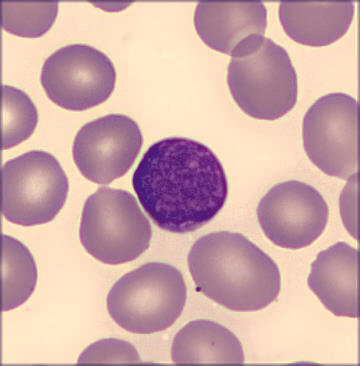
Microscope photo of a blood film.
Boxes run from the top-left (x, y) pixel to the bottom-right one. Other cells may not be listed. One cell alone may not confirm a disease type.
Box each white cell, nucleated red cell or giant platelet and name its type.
Follicular lymphoma cell: (131, 134) to (228, 234)